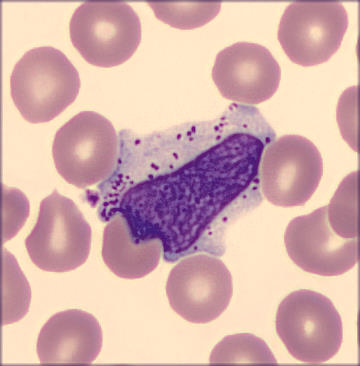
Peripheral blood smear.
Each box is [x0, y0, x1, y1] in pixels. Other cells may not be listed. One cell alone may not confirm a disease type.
Large granular lymphocyte: [94, 107, 277, 268]